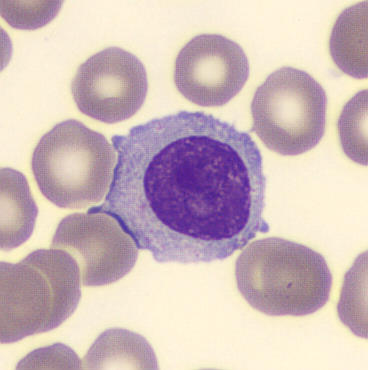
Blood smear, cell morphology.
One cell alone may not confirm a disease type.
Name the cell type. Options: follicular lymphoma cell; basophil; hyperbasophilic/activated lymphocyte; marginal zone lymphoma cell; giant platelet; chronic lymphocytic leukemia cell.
The cell is a hyperbasophilic/activated lymphocyte.